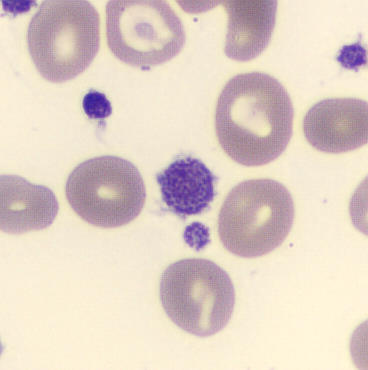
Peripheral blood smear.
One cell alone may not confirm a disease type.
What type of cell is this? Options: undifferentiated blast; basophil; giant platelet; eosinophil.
Giant platelet.